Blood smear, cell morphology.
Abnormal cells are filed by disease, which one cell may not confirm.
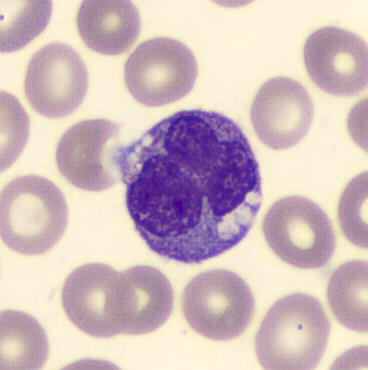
Cell type: monocyte.